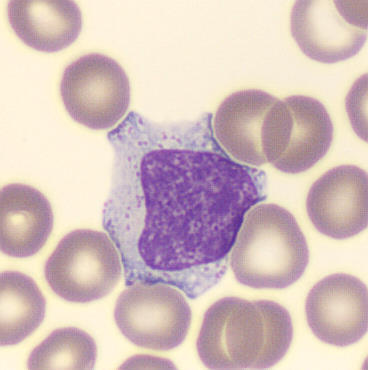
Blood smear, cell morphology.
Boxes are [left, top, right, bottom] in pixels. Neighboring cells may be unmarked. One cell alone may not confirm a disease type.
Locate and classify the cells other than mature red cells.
Large granular lymphocyte: [97, 106, 265, 300]